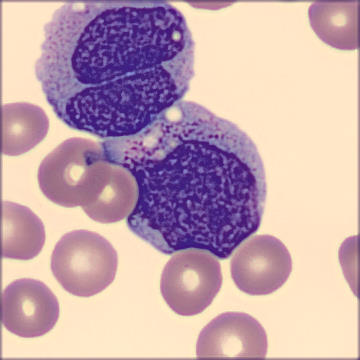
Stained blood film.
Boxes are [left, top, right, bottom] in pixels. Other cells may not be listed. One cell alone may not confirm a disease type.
Acute promyelocytic leukemia (AML-M3) cell: [36, 2, 196, 144]
Acute promyelocytic leukemia (AML-M3) cell: [110, 100, 270, 262]